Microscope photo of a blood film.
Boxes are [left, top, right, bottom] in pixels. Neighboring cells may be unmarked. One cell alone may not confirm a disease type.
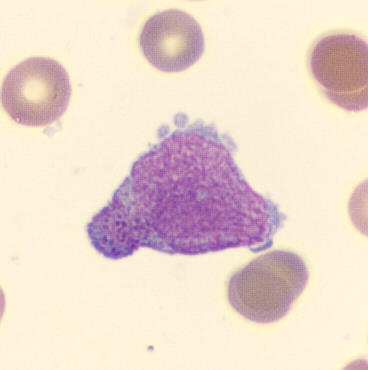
Acute promyelocytic leukemia (AML-M3) cell: [84, 118, 284, 260]